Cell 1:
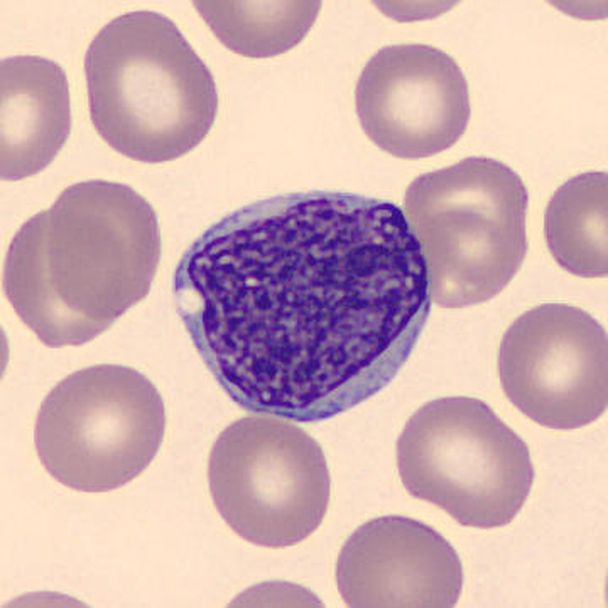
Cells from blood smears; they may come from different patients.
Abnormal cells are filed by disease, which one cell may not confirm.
Monoblast.
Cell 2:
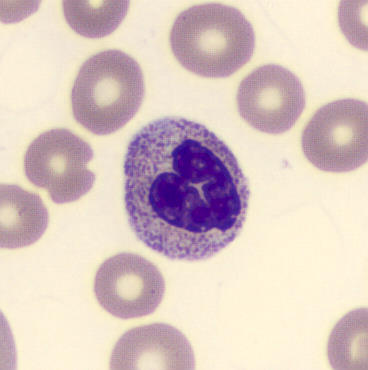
Neutrophil.
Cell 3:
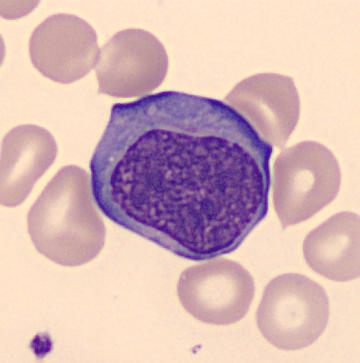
Hyperbasophilic/activated lymphocyte.
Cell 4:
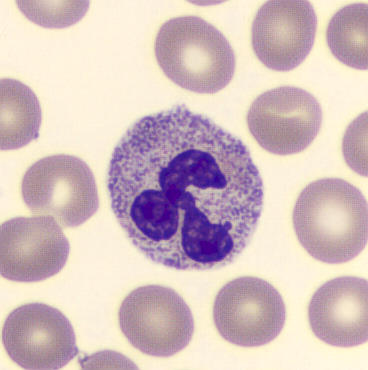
Neutrophil.